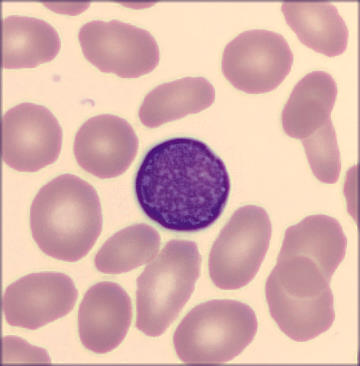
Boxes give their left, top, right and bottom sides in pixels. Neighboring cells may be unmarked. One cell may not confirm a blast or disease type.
Blood smear, cell morphology.
Lymphoblast: left=132, top=134, right=230, bottom=233